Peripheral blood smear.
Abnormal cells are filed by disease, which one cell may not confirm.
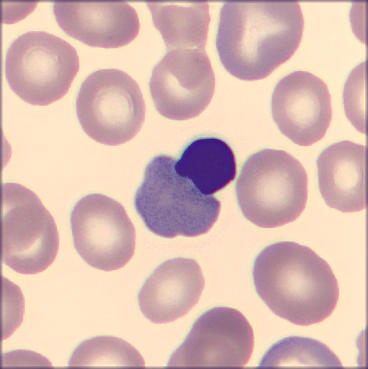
The cell is an erythroblast.